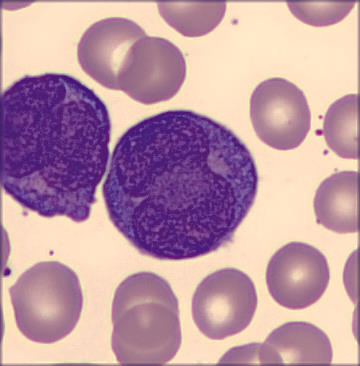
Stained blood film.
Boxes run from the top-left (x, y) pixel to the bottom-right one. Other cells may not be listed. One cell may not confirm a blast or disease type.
Acute promyelocytic leukemia (AML-M3) cell: (0, 71) to (112, 221)
Acute promyelocytic leukemia (AML-M3) cell: (101, 108) to (260, 260)